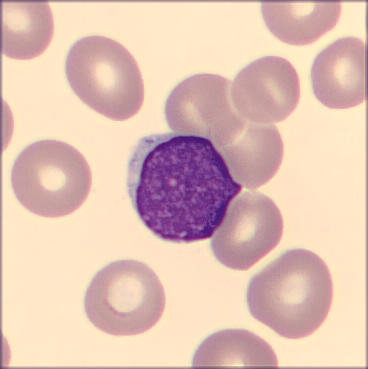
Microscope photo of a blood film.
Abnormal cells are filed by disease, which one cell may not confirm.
This is a lymphoblast.